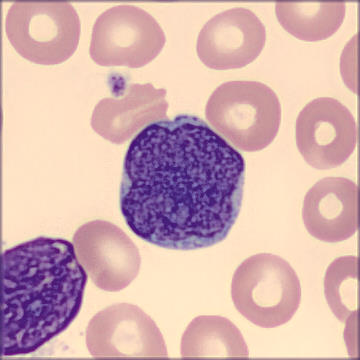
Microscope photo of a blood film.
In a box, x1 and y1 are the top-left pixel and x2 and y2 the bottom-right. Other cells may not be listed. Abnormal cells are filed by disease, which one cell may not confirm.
Undifferentiated blast: x1=118 y1=113 x2=248 y2=253